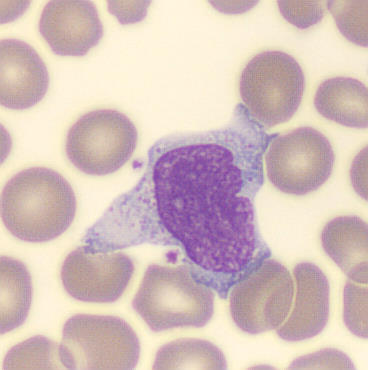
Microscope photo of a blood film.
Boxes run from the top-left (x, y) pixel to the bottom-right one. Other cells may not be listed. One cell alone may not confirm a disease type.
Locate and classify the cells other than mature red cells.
Large granular lymphocyte: (103, 112) to (275, 298)